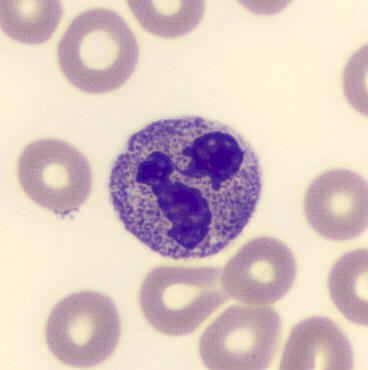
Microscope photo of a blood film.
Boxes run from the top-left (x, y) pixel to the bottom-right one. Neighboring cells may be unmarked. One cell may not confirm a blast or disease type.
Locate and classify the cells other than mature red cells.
Neutrophil: (105, 112) to (265, 263)